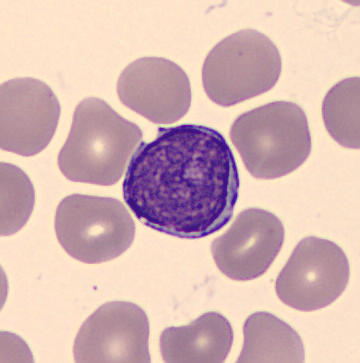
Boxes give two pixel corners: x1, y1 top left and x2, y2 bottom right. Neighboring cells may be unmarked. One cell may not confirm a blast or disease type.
Microscope photo of a blood film.
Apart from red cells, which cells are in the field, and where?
Chronic lymphocytic leukemia cell: x1=122 y1=122 x2=240 y2=240